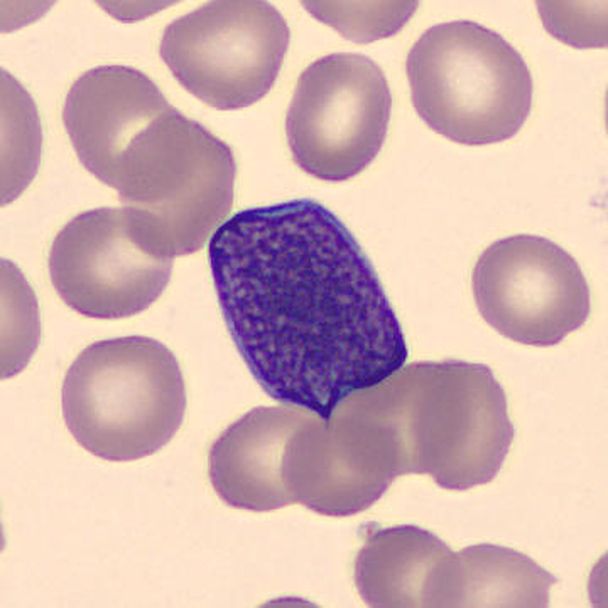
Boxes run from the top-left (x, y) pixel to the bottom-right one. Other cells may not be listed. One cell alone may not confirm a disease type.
Peripheral blood smear.
Undifferentiated blast: (207, 196) to (408, 416)